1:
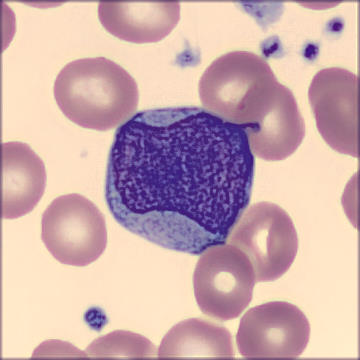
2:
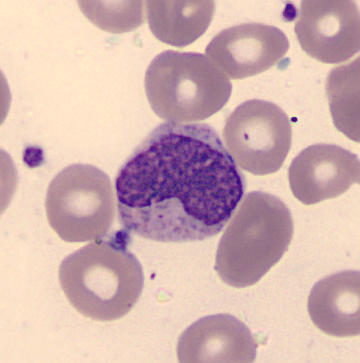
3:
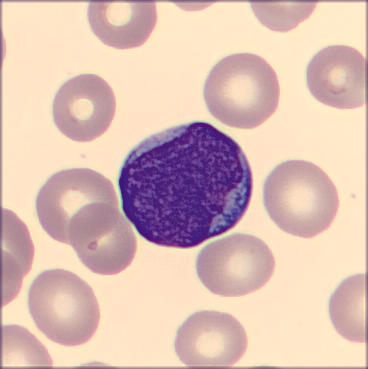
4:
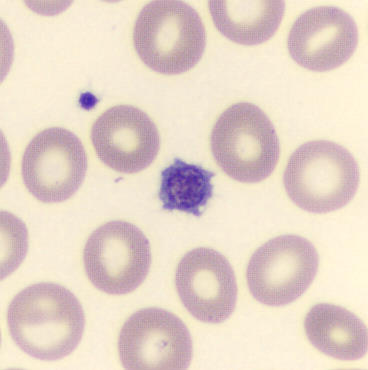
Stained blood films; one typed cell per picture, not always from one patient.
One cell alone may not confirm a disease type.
1: myeloblast
2: metamyelocyte
3: lymphoblast
4: giant platelet